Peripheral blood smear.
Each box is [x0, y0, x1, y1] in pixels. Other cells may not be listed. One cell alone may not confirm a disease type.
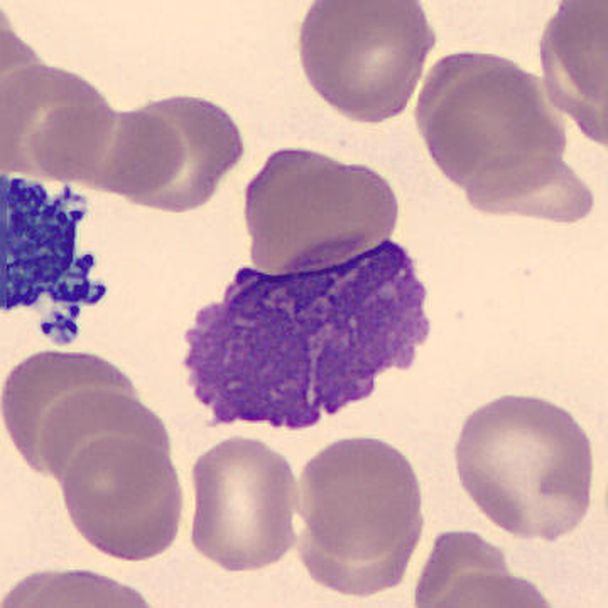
[182, 230, 432, 431]: lysed cell